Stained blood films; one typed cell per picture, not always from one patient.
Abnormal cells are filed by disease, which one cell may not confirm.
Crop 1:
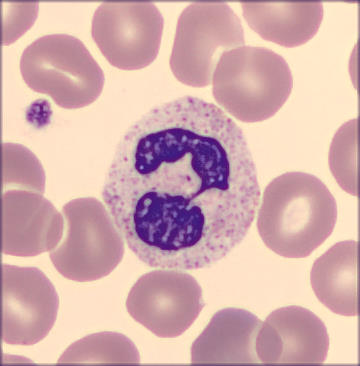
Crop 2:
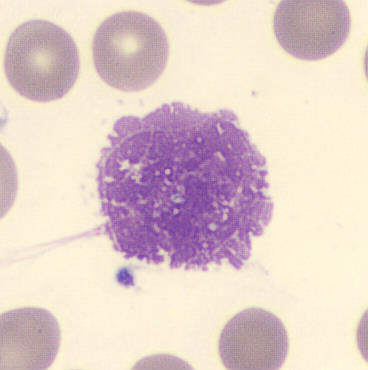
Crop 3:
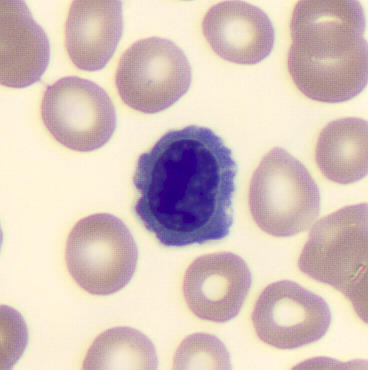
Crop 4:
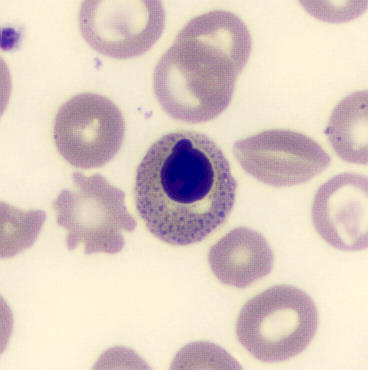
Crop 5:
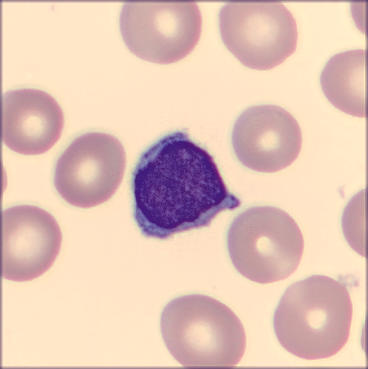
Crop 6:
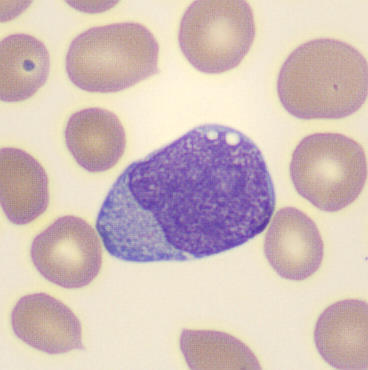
Crop 1: neutrophil
Crop 2: lysed cell
Crop 3: erythroblast
Crop 4: erythroblast
Crop 5: lymphocyte
Crop 6: myeloblast